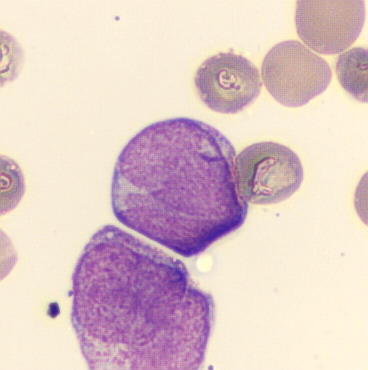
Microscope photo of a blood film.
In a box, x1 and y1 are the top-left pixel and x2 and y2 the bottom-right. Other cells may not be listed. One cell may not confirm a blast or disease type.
Acute promyelocytic leukemia (AML-M3) cell: x1=54 y1=239 x2=204 y2=370
Acute promyelocytic leukemia (AML-M3) cell: x1=105 y1=114 x2=251 y2=260